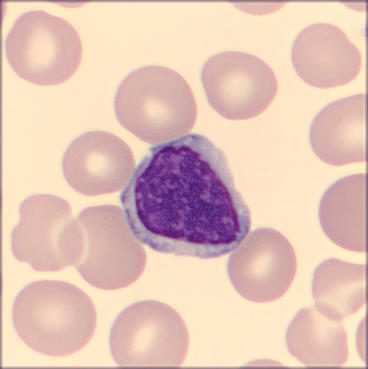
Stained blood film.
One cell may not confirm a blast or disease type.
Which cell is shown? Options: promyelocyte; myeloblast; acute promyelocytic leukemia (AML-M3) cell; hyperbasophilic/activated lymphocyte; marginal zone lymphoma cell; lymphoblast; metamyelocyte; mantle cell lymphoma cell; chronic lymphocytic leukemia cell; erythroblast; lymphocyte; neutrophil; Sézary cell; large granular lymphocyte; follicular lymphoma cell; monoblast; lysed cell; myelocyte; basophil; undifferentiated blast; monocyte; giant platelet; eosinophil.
This is a lymphocyte.